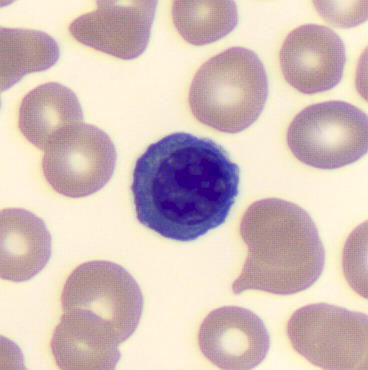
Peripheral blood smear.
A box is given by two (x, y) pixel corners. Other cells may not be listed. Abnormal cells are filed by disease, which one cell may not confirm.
Erythroblast: (128, 129)-(243, 243)